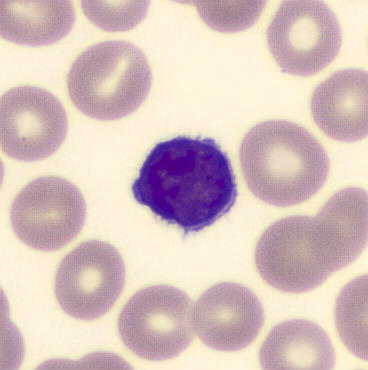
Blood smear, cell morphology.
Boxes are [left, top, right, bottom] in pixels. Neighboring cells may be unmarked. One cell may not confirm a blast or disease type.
[131, 132, 239, 233]: lymphocyte